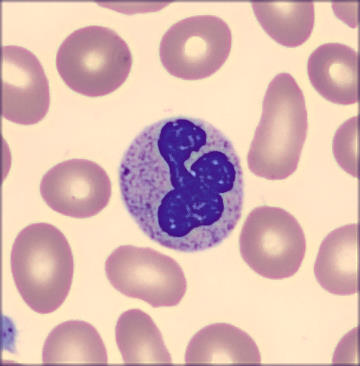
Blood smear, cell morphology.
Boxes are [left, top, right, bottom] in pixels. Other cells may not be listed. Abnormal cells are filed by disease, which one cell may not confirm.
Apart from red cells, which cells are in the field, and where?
Neutrophil: [117, 115, 246, 255]